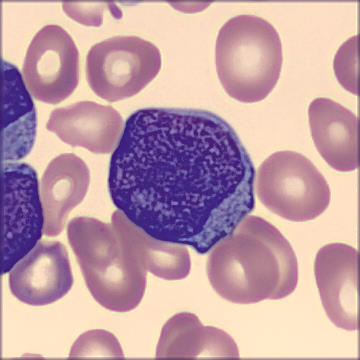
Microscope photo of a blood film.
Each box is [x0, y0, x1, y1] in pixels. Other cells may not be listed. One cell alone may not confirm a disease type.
[107, 104, 256, 252]: undifferentiated blast